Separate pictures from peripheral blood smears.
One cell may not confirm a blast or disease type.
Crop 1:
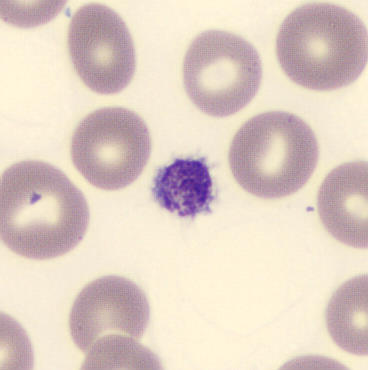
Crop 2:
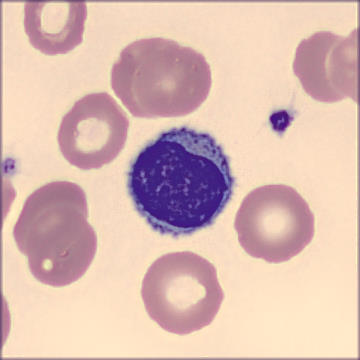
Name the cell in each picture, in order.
Crop 1: giant platelet
Crop 2: large granular lymphocyte